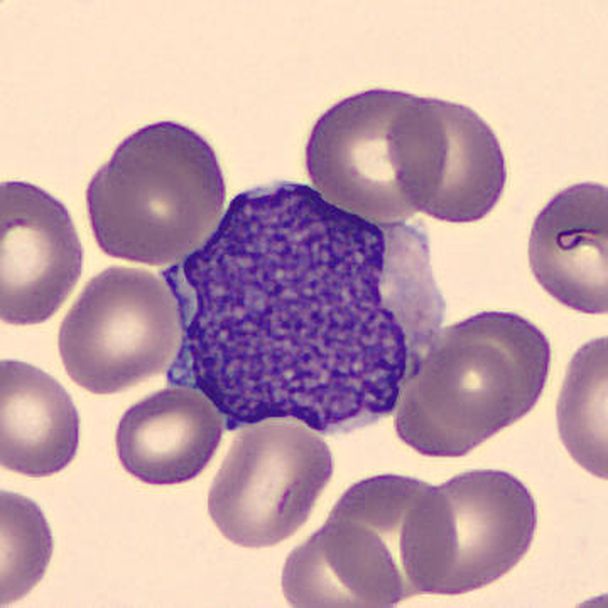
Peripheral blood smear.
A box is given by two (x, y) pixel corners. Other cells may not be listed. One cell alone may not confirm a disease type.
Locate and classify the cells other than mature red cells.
Myeloblast: (157, 179)-(443, 439)